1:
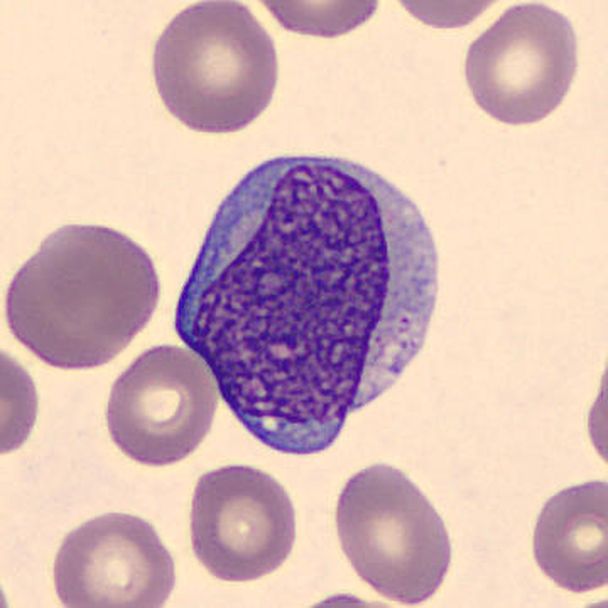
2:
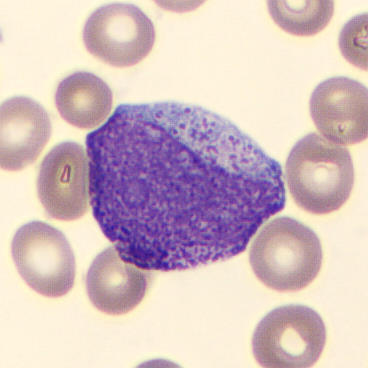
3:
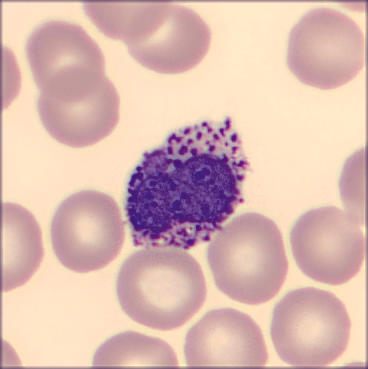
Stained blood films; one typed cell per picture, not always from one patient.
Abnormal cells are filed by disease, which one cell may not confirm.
1: myeloblast
2: promyelocyte
3: basophil